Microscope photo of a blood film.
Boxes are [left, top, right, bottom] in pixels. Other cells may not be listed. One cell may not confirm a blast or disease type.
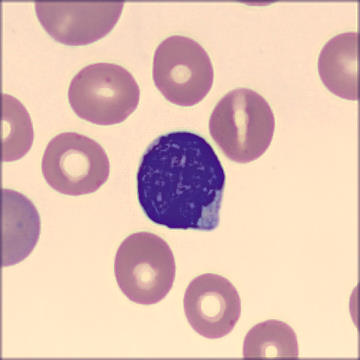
Lymphoblast: [135, 129, 226, 231]